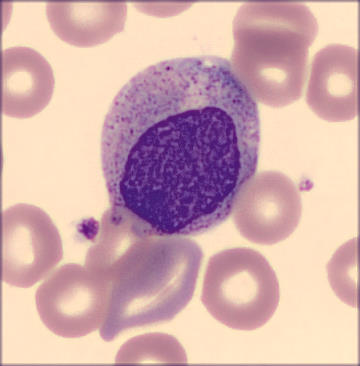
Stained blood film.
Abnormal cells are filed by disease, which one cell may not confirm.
The cell is a promyelocyte.